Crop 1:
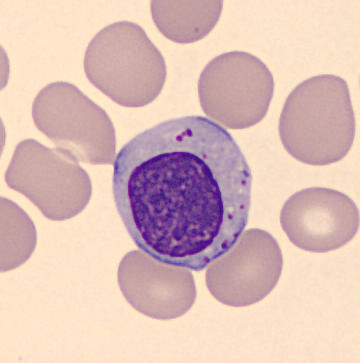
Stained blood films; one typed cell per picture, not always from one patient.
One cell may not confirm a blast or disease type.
Large granular lymphocyte.
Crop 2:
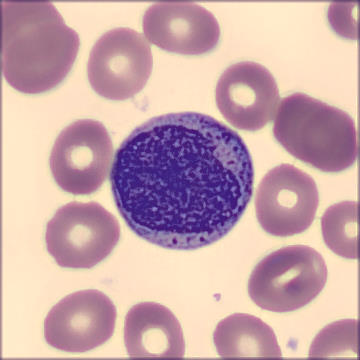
Acute promyelocytic leukemia (AML-M3) cell.
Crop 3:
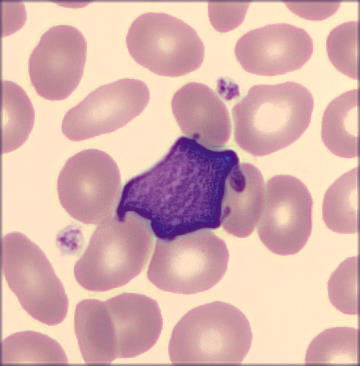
Lymphoblast.
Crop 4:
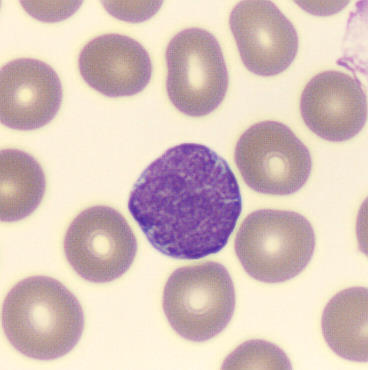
Undifferentiated blast.